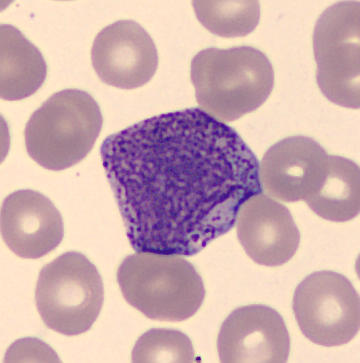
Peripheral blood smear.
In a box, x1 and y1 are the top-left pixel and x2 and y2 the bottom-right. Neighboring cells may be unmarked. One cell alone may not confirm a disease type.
x1=99 y1=106 x2=261 y2=257: myelocyte